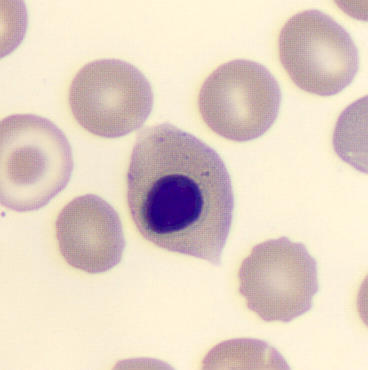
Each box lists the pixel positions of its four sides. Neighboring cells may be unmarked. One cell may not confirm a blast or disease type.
Stained blood film.
left=125, top=122, right=237, bottom=263: erythroblast